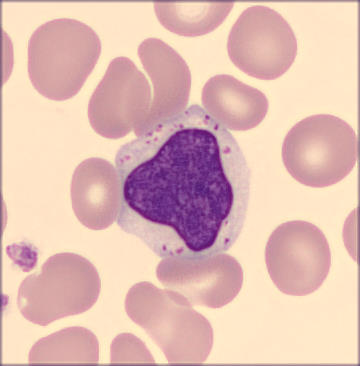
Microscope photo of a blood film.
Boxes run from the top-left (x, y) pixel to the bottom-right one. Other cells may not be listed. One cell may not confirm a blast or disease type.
(113, 106) to (252, 262): large granular lymphocyte